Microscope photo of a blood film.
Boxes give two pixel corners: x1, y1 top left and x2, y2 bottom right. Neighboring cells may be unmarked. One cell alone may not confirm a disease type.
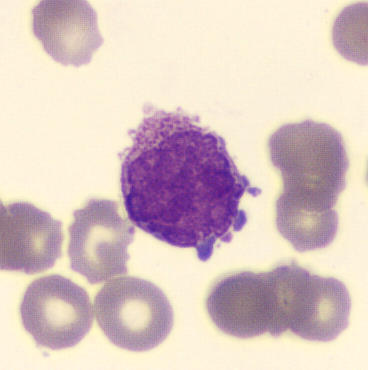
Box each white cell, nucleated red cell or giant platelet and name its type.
Acute promyelocytic leukemia (AML-M3) cell: x1=118 y1=102 x2=248 y2=260